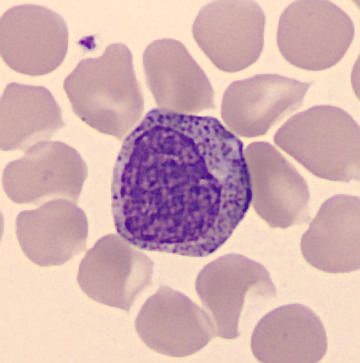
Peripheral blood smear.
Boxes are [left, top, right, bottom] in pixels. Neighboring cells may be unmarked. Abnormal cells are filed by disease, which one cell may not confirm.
[109, 108, 253, 258]: myelocyte